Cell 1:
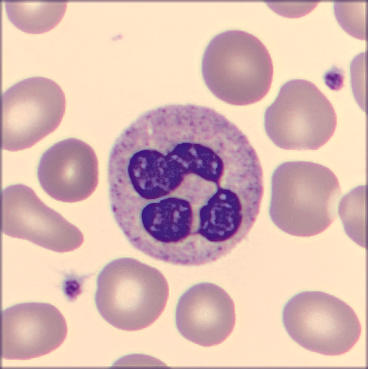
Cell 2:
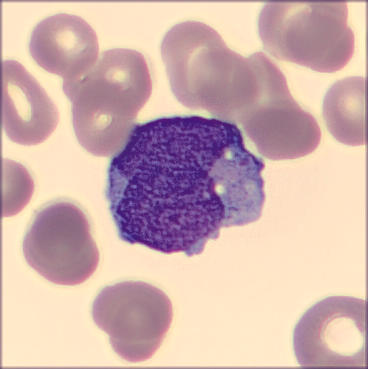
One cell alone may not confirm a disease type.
Cells from blood smears; they may come from different patients.
Cell 1: neutrophil
Cell 2: acute promyelocytic leukemia (AML-M3) cell